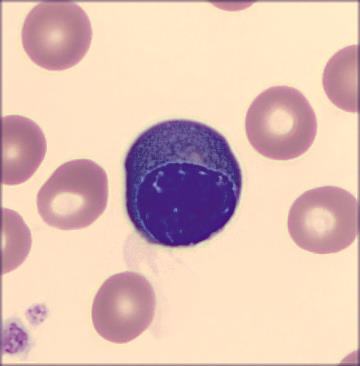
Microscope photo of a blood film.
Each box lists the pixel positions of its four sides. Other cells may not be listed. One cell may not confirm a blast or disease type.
left=121, top=117, right=244, bottom=249: erythroblast